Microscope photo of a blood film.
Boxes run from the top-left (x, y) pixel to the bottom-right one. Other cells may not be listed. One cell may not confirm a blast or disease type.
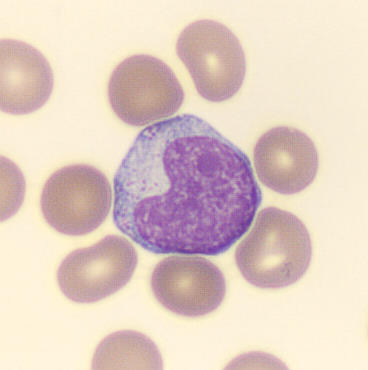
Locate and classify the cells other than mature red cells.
Large granular lymphocyte: (109, 110) to (263, 256)